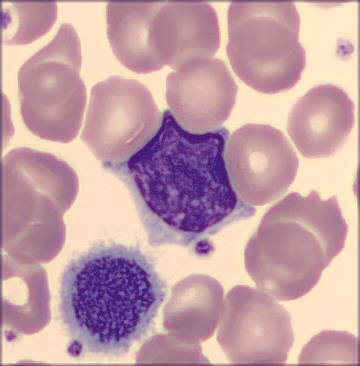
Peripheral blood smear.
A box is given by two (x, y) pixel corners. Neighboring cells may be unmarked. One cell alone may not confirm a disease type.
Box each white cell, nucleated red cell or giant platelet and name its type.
Giant platelet: (42, 226)-(156, 340)
Chronic lymphocytic leukemia cell: (124, 112)-(242, 248)